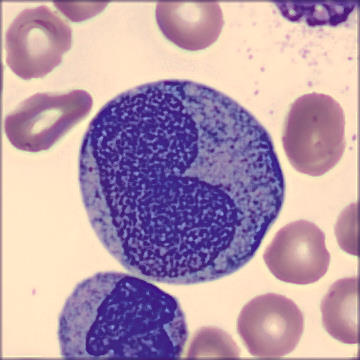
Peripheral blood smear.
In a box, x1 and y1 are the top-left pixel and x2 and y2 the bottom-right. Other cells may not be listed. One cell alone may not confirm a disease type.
x1=79 y1=76 x2=285 y2=287: acute promyelocytic leukemia (AML-M3) cell